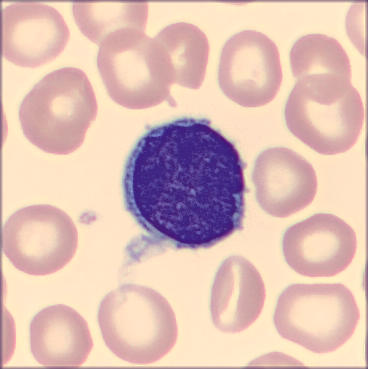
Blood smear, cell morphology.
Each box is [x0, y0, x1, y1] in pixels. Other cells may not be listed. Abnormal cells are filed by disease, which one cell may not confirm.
[121, 113, 247, 253]: Sézary cell